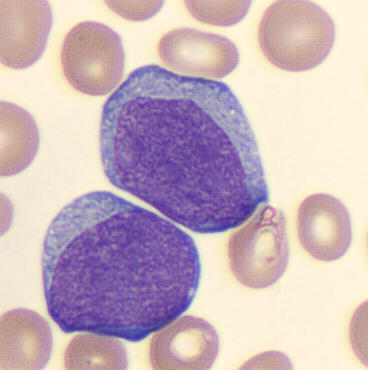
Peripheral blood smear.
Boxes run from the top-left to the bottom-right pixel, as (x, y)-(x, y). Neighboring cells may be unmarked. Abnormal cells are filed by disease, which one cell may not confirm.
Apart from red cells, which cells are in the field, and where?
Myeloblast: (35, 189)-(207, 345)
Myeloblast: (93, 62)-(271, 238)